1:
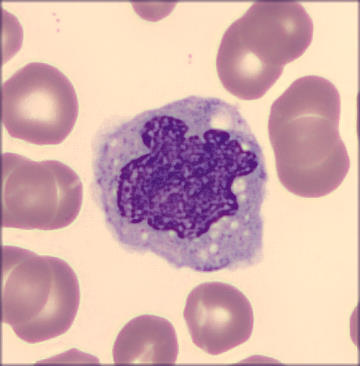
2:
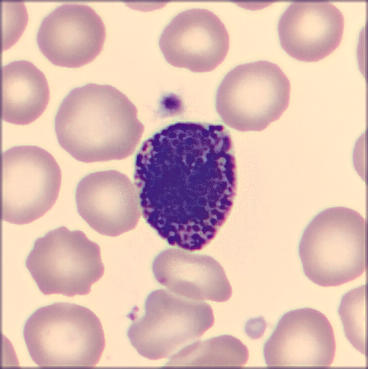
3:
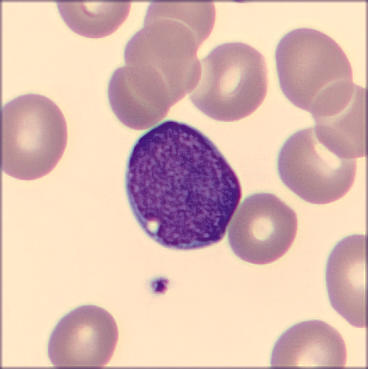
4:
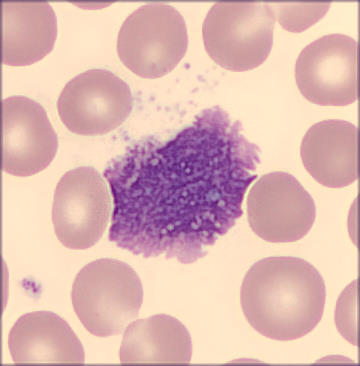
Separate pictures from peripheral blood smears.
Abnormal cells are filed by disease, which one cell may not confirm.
1: monocyte
2: basophil
3: lymphoblast
4: lysed cell